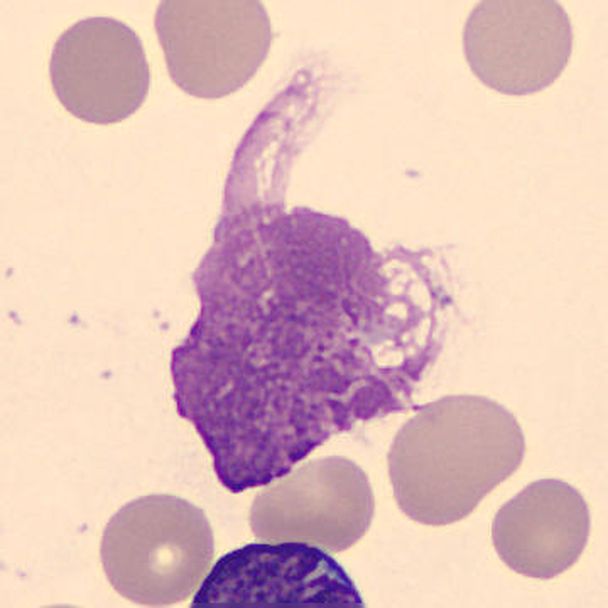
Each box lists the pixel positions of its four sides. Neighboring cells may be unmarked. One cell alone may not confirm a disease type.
Peripheral blood smear.
Lysed cell: left=171, top=205, right=454, bottom=490